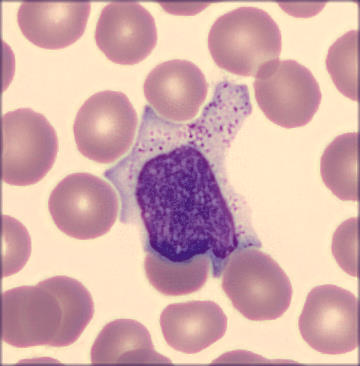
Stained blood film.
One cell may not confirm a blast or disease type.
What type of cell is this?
Large granular lymphocyte.